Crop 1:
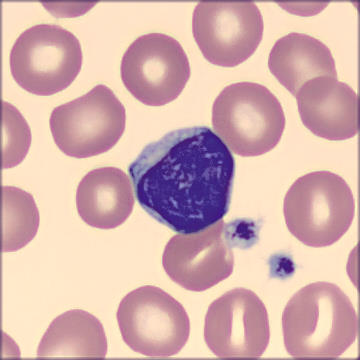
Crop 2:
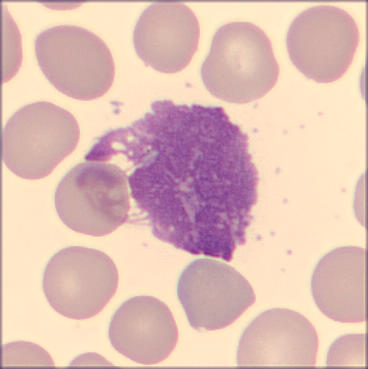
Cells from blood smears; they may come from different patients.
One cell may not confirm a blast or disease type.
Crop 1: chronic lymphocytic leukemia cell
Crop 2: lysed cell